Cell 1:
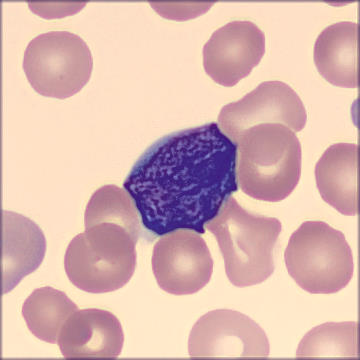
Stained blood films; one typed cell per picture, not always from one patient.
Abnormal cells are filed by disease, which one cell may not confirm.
Lymphoblast.
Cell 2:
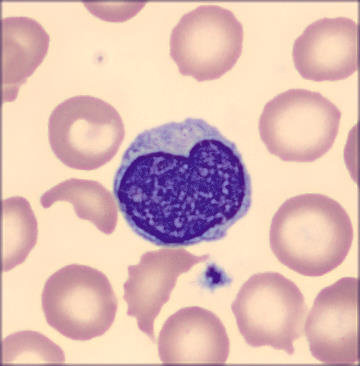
Follicular lymphoma cell.
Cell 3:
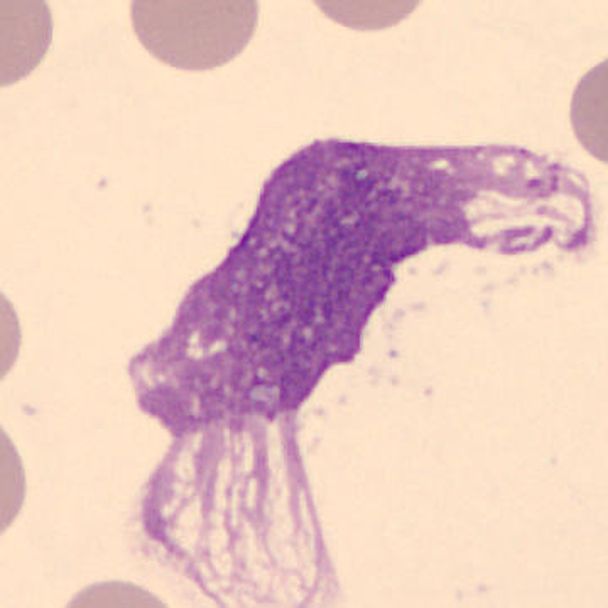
Lysed cell.